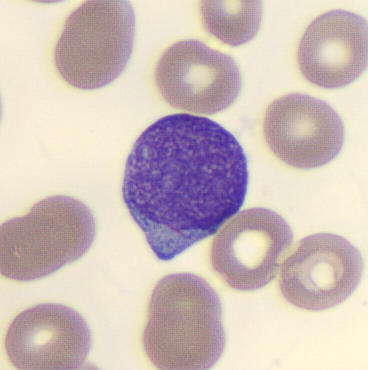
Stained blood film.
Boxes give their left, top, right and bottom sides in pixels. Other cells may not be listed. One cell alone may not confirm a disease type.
left=119, top=110, right=254, bottom=262: myeloblast